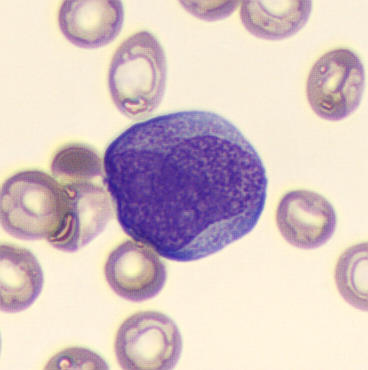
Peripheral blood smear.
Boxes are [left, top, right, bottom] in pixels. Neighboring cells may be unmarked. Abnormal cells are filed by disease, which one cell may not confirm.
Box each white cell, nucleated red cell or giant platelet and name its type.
Acute promyelocytic leukemia (AML-M3) cell: [100, 107, 272, 265]